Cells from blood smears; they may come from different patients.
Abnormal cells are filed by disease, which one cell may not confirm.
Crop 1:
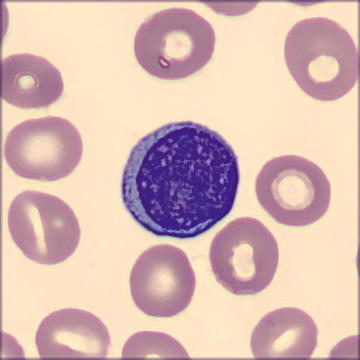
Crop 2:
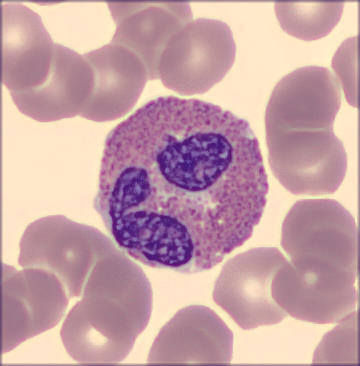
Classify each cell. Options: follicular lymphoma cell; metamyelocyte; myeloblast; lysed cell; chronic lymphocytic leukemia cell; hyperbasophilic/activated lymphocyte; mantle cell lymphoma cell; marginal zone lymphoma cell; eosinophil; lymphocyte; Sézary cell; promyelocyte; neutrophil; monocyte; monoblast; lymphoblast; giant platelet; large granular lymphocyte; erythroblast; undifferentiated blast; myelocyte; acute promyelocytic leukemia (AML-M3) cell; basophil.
Crop 1: lymphocyte
Crop 2: eosinophil